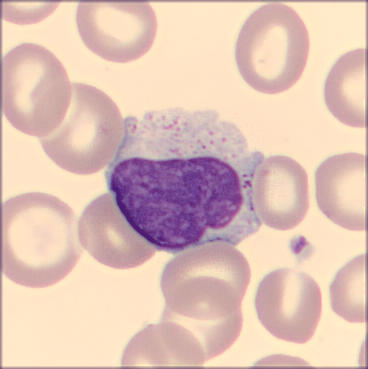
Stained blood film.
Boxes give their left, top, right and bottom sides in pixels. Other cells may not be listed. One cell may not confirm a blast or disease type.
Large granular lymphocyte: left=103, top=104, right=261, bottom=254